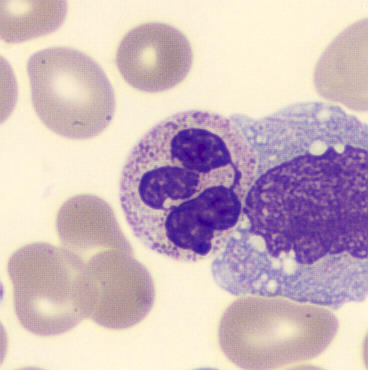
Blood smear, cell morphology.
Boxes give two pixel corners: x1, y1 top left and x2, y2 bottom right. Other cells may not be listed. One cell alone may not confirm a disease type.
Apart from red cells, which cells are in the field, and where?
Neutrophil: x1=117 y1=105 x2=260 y2=264
Monocyte: x1=205 y1=96 x2=368 y2=313